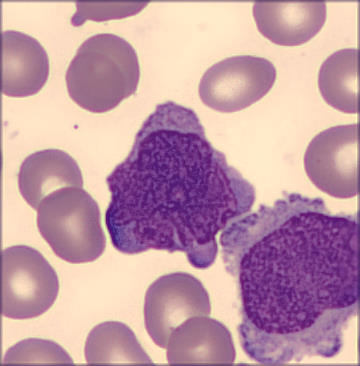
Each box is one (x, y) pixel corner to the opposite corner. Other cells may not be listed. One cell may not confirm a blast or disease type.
Peripheral blood smear.
Acute promyelocytic leukemia (AML-M3) cell: (103, 100) to (252, 263)
Acute promyelocytic leukemia (AML-M3) cell: (216, 184) to (353, 366)